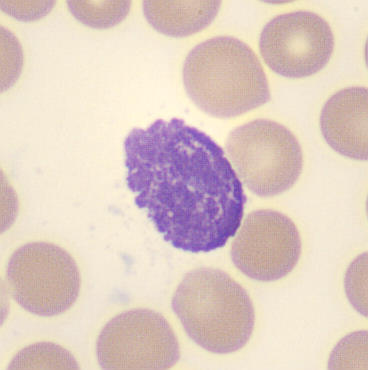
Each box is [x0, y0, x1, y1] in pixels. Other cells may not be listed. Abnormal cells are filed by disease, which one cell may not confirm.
Stained blood film.
Lysed cell: [122, 115, 249, 257]